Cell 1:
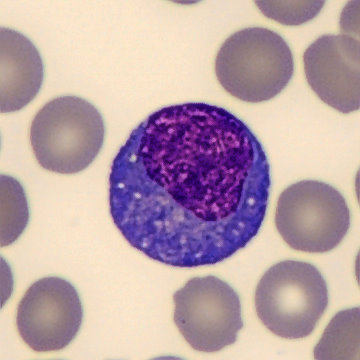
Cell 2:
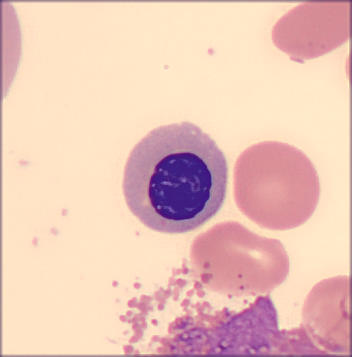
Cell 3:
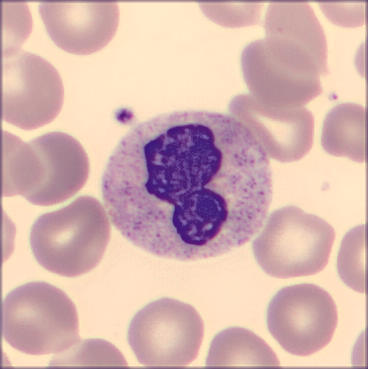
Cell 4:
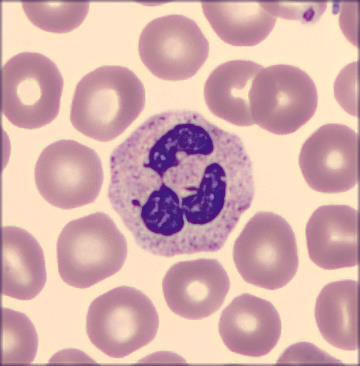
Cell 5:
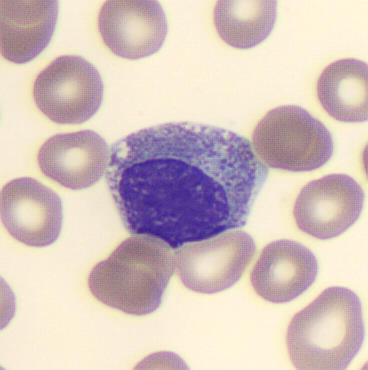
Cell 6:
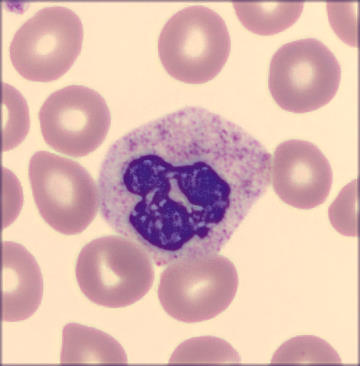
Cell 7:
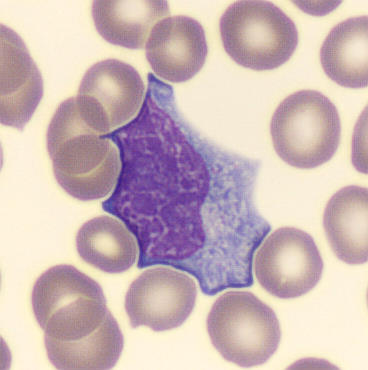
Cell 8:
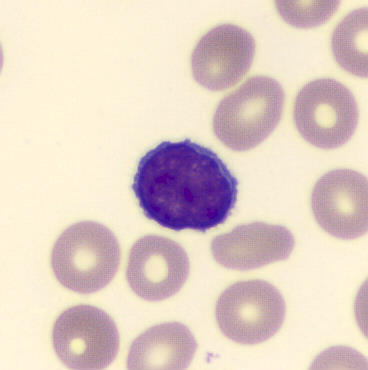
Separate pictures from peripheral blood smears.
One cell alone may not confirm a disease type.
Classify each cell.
Cell 1: hyperbasophilic/activated lymphocyte
Cell 2: erythroblast
Cell 3: neutrophil
Cell 4: neutrophil
Cell 5: myelocyte
Cell 6: neutrophil
Cell 7: hyperbasophilic/activated lymphocyte
Cell 8: lymphocyte